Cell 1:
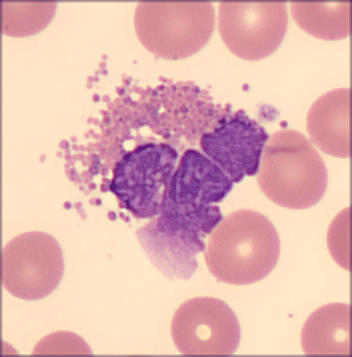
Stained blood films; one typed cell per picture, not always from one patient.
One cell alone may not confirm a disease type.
Eosinophil.
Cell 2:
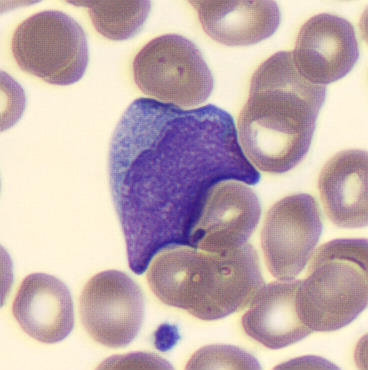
Undifferentiated blast.
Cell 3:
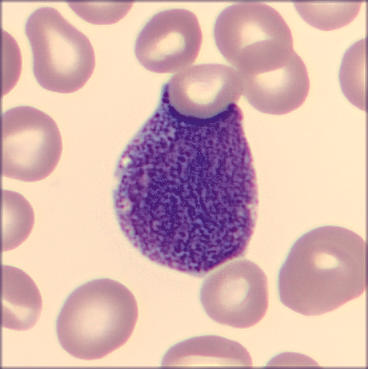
Myeloblast.